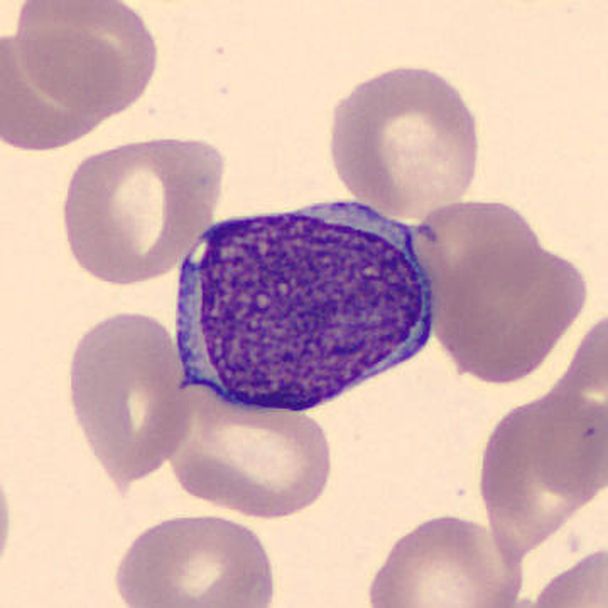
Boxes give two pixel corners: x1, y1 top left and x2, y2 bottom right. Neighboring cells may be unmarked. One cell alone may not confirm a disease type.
Stained blood film.
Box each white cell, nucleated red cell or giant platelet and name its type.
Myeloblast: x1=175 y1=196 x2=437 y2=414